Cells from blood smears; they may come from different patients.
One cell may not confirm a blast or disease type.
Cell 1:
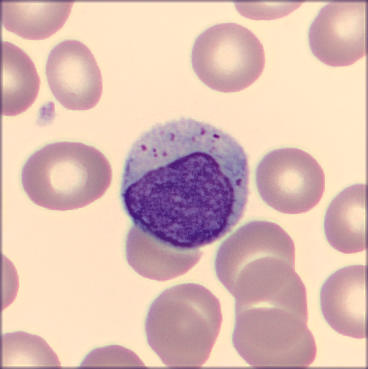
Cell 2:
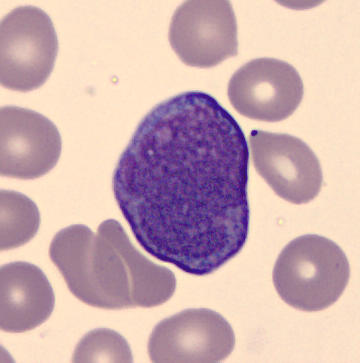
Cell 1: large granular lymphocyte
Cell 2: myeloblast